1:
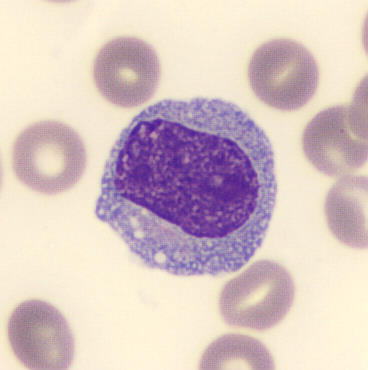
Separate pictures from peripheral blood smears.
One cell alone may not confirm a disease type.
Monocyte.
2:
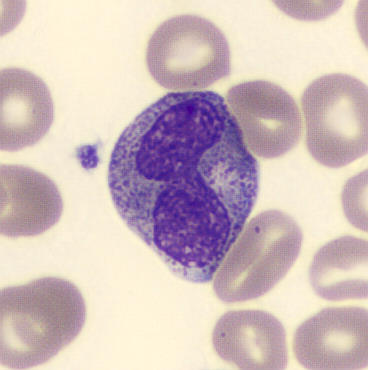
Neutrophil.
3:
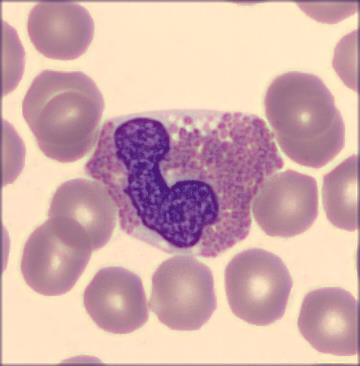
Eosinophil.